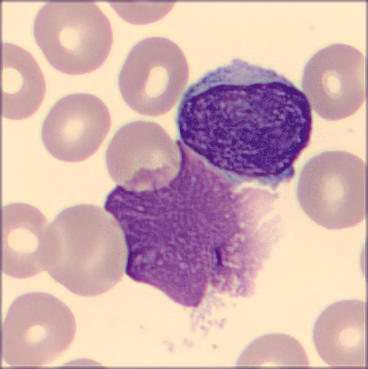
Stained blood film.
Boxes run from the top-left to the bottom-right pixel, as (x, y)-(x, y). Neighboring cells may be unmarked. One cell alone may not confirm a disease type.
Lysed cell: (102, 158)-(275, 308)
Marginal zone lymphoma cell: (171, 46)-(307, 164)